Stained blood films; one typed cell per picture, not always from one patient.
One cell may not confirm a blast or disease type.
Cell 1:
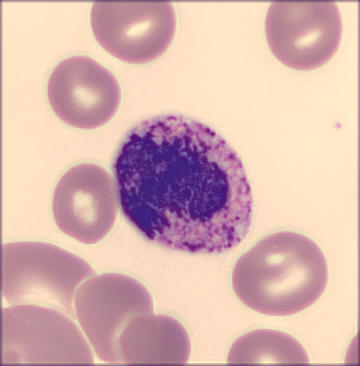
Basophil.
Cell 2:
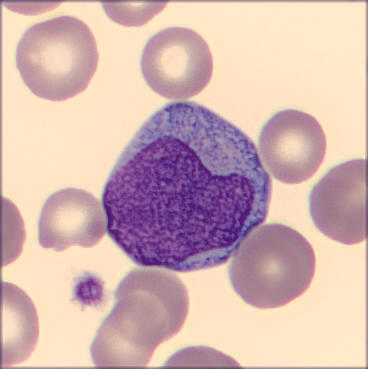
Myeloblast.
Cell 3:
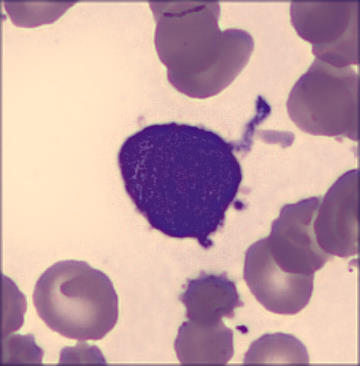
Acute promyelocytic leukemia (AML-M3) cell.
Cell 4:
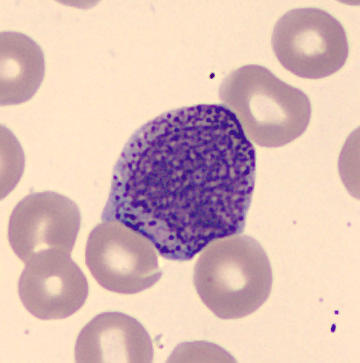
Myelocyte.